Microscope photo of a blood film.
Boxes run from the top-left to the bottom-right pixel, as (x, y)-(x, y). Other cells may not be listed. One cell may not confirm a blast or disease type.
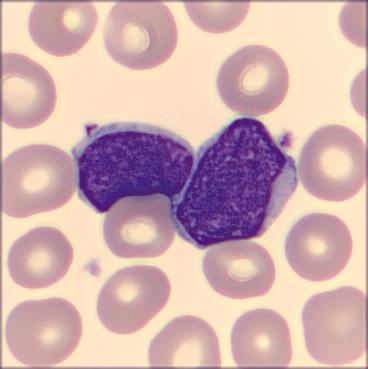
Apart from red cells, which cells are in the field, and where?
Chronic lymphocytic leukemia cell: (71, 118)-(193, 217)
Chronic lymphocytic leukemia cell: (186, 118)-(313, 251)